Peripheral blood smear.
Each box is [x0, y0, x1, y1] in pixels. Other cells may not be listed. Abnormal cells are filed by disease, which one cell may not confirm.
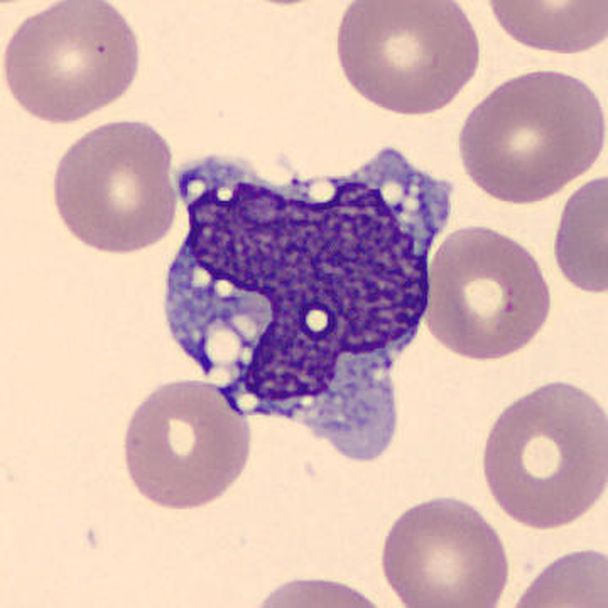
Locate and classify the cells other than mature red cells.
Monoblast: [163, 147, 448, 463]